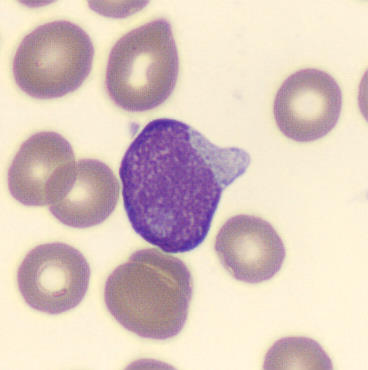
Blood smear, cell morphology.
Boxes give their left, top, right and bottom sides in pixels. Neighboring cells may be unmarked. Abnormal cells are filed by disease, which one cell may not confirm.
Undifferentiated blast: left=115, top=115, right=239, bottom=258